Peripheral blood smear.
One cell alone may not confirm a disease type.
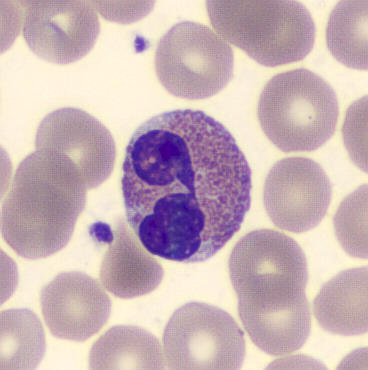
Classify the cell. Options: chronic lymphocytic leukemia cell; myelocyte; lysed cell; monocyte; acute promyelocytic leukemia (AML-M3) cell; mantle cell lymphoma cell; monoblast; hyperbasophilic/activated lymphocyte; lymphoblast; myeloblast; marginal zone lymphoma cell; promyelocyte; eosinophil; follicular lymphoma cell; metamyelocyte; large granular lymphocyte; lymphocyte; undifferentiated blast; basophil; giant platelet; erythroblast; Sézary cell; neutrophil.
Eosinophil.